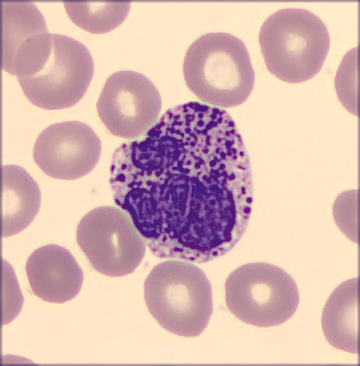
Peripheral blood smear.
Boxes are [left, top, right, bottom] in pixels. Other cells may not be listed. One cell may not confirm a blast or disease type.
[108, 100, 255, 264]: basophil